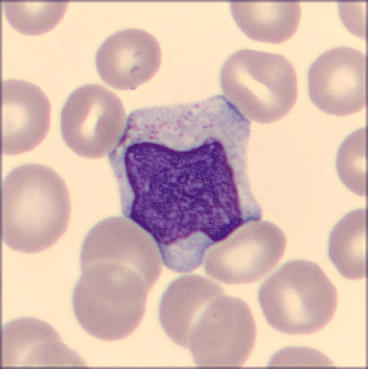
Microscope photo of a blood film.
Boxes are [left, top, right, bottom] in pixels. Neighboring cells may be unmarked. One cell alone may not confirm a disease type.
[108, 95, 256, 274]: large granular lymphocyte